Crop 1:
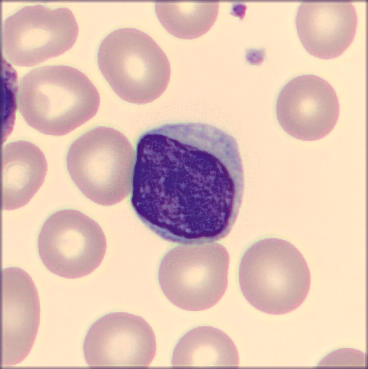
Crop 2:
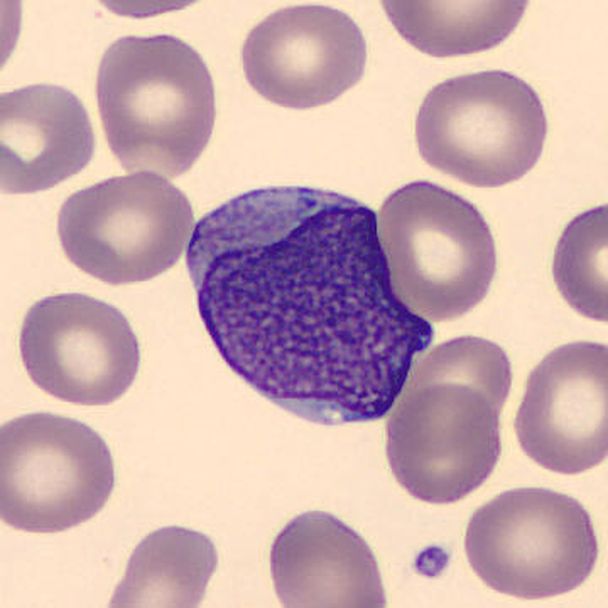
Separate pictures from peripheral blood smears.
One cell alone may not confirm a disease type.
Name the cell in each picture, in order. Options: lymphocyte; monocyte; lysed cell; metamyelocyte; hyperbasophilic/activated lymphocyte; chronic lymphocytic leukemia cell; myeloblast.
Crop 1: chronic lymphocytic leukemia cell
Crop 2: myeloblast